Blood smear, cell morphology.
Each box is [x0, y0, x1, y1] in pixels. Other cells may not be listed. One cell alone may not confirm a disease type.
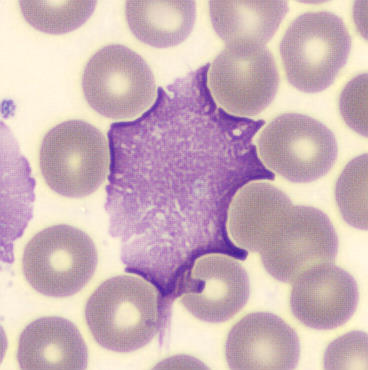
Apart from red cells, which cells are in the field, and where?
Lysed cell: [102, 66, 274, 307]